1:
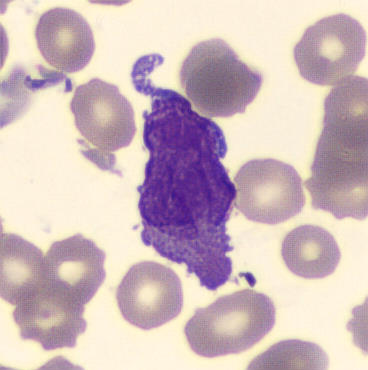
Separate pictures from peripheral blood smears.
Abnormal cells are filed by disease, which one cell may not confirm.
Acute promyelocytic leukemia (AML-M3) cell.
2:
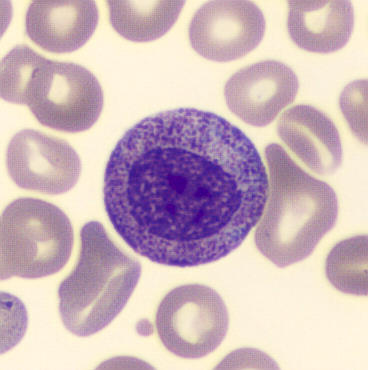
Promyelocyte.
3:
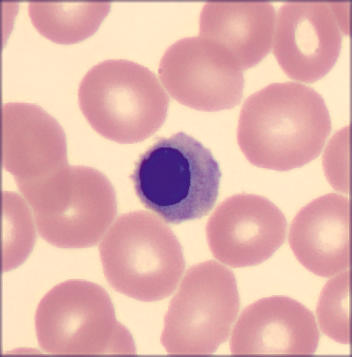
Erythroblast.
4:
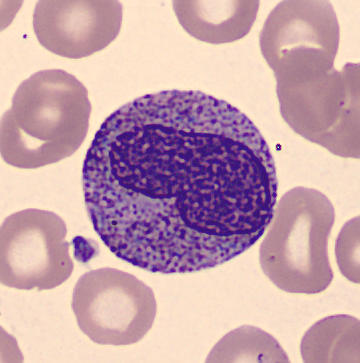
Metamyelocyte.
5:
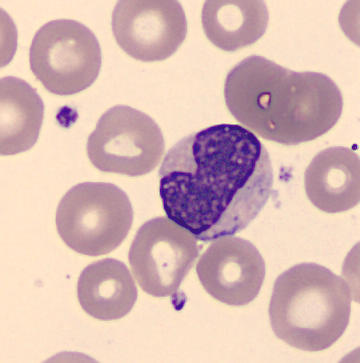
Metamyelocyte.
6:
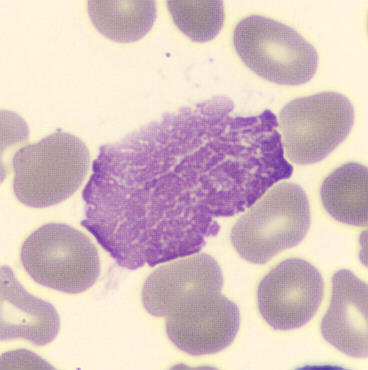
Lysed cell.